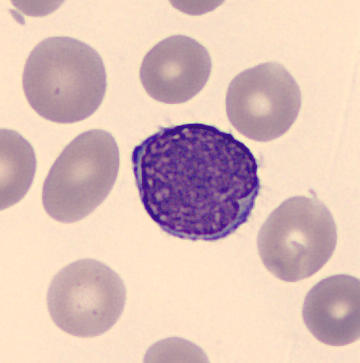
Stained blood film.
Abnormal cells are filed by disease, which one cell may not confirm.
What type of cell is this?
This is a mantle cell lymphoma cell.